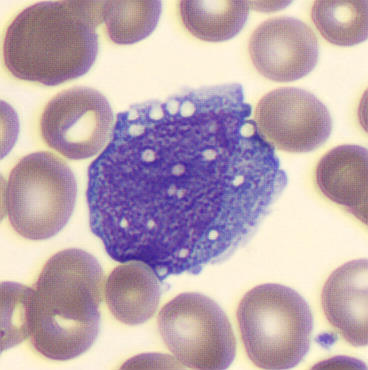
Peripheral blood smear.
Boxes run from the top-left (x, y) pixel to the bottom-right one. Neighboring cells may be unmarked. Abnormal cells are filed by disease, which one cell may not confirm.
Monoblast: (81, 80) to (286, 279)